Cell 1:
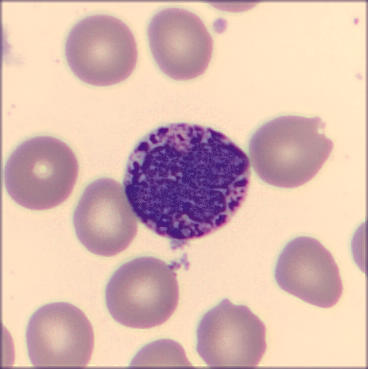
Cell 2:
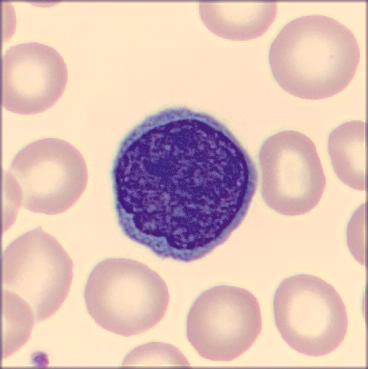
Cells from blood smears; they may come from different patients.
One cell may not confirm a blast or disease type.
Cell 1: basophil
Cell 2: Sézary cell